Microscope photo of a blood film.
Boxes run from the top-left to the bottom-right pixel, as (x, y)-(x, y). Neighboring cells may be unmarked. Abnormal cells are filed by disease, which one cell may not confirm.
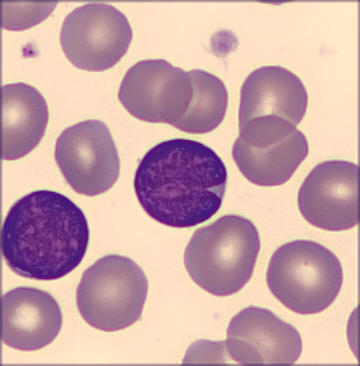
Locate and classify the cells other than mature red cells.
Follicular lymphoma cell: (1, 188)-(84, 276)
Follicular lymphoma cell: (131, 135)-(227, 229)